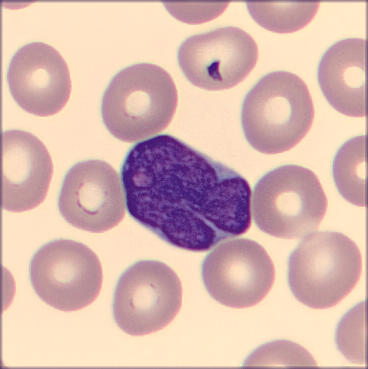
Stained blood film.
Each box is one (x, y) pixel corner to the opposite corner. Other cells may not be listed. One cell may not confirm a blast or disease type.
Follicular lymphoma cell: (119, 132) to (251, 253)